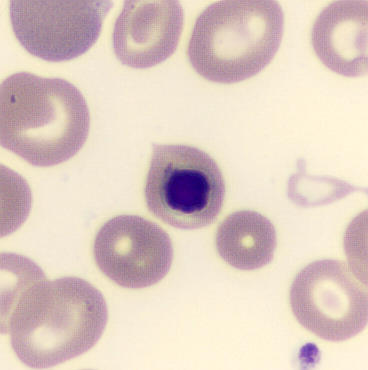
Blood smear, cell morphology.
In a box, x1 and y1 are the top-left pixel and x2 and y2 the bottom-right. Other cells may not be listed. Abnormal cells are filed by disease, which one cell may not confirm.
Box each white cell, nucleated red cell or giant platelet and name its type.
Erythroblast: x1=144 y1=143 x2=227 y2=230